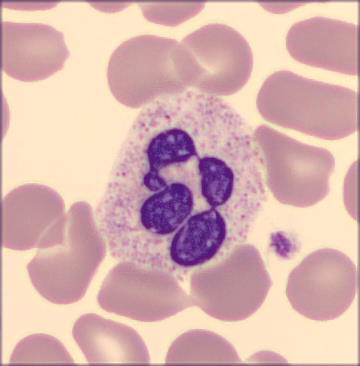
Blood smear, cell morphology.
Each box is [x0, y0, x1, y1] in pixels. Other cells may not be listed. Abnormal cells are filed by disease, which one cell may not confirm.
[96, 92, 267, 282]: neutrophil